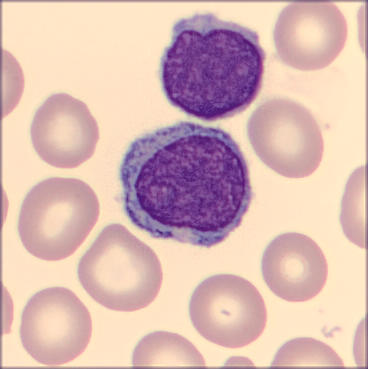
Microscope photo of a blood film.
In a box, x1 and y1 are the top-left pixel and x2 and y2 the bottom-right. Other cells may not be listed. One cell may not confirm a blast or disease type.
x1=118 y1=119 x2=254 y2=248: marginal zone lymphoma cell
x1=146 y1=22 x2=267 y2=111: marginal zone lymphoma cell